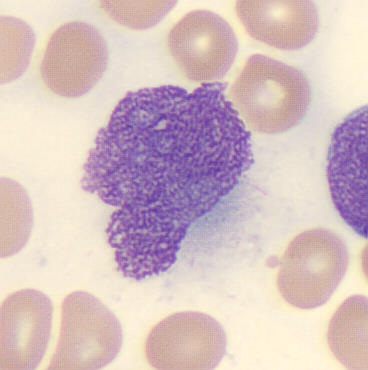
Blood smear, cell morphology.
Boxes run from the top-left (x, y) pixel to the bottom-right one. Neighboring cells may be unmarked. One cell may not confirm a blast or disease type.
Lysed cell: (80, 77) to (260, 287)